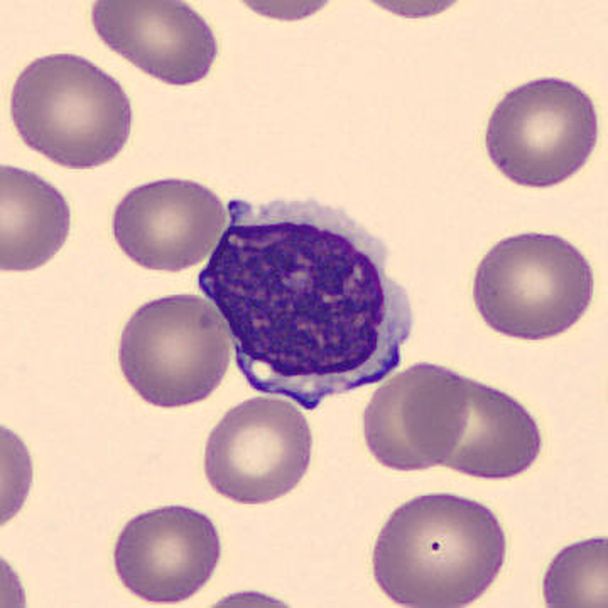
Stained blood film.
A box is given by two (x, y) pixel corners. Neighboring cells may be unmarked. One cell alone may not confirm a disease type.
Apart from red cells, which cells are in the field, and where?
Marginal zone lymphoma cell: (199, 193)-(412, 409)